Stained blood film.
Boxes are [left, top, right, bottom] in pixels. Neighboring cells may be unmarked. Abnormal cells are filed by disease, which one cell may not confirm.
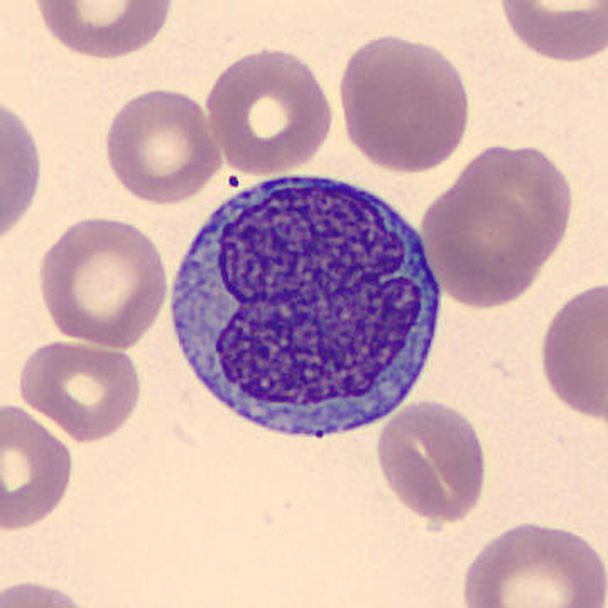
Monoblast: [169, 173, 443, 440]